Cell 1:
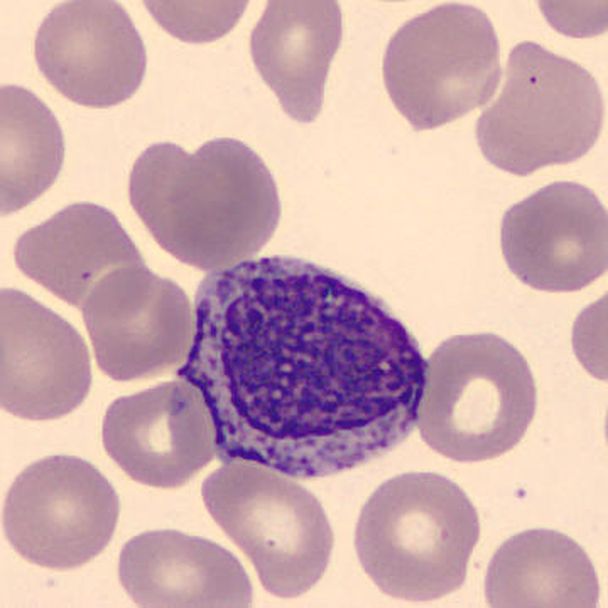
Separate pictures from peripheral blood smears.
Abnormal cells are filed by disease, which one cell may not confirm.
Myelocyte.
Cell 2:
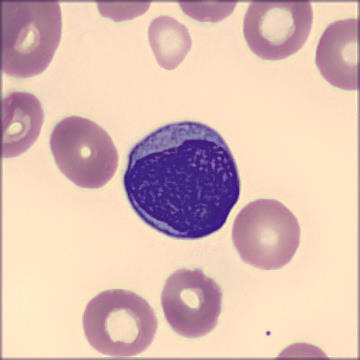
Undifferentiated blast.